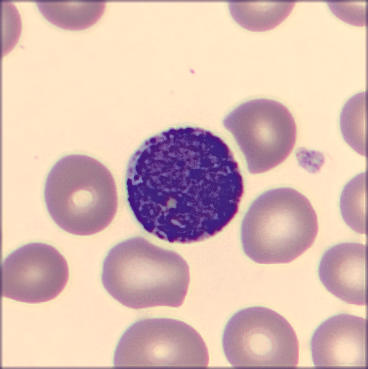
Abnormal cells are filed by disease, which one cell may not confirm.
Blood smear, cell morphology.
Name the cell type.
This is a basophil.